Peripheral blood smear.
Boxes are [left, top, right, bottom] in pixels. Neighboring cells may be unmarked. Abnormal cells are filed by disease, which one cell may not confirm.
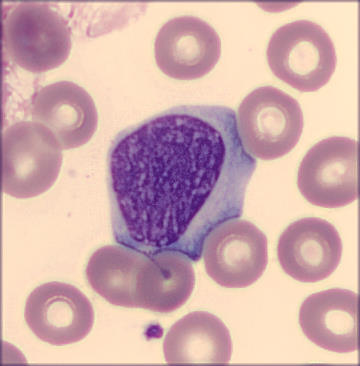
[103, 106, 252, 261]: hyperbasophilic/activated lymphocyte